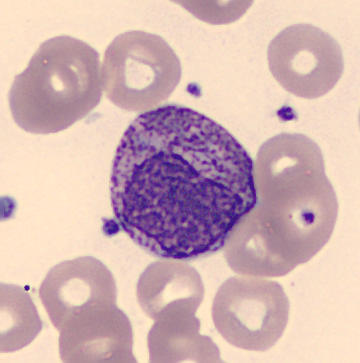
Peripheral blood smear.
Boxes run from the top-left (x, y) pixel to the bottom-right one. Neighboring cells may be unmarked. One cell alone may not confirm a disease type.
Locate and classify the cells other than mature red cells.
Myelocyte: (107, 104) to (257, 260)